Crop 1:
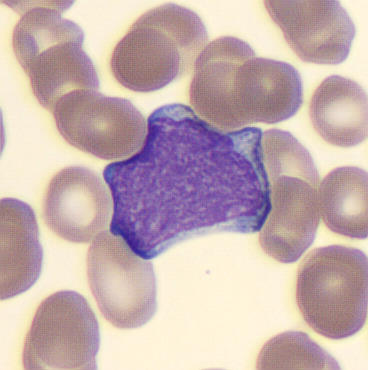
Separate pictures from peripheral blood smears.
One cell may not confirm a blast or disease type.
Undifferentiated blast.
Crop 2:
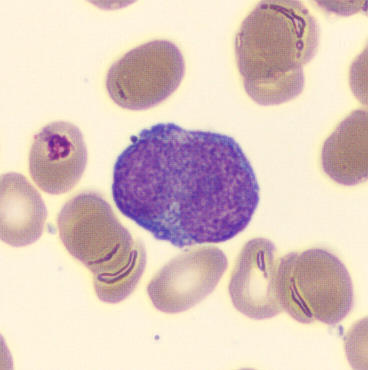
Acute promyelocytic leukemia (AML-M3) cell.